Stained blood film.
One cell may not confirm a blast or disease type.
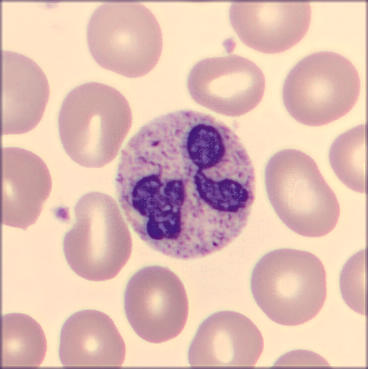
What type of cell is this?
This is a neutrophil.